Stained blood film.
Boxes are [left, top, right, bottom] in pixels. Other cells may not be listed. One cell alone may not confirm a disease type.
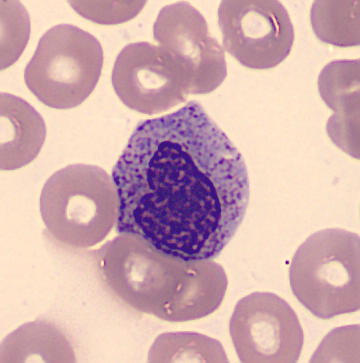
Metamyelocyte: [109, 102, 253, 264]